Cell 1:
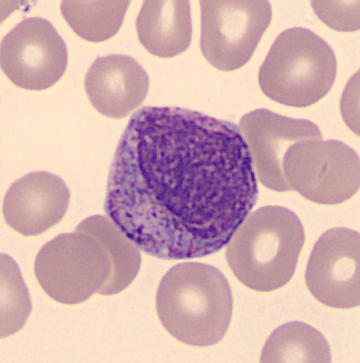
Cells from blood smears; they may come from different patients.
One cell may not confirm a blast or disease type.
Myelocyte.
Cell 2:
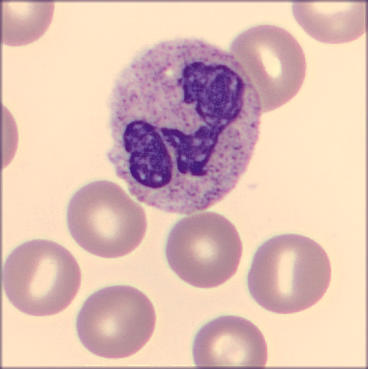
Neutrophil.
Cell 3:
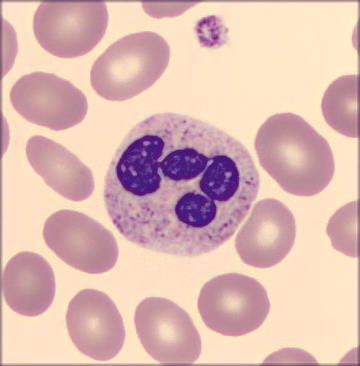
Neutrophil.
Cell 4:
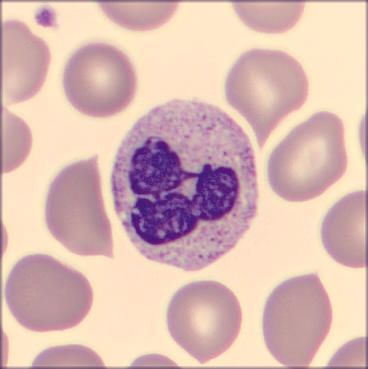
Neutrophil.